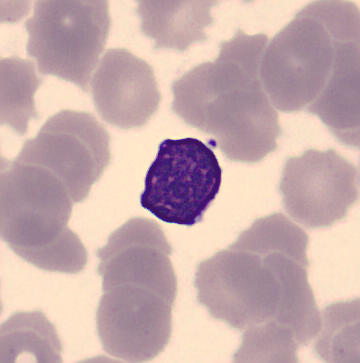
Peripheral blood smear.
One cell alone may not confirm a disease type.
The cell is a follicular lymphoma cell.